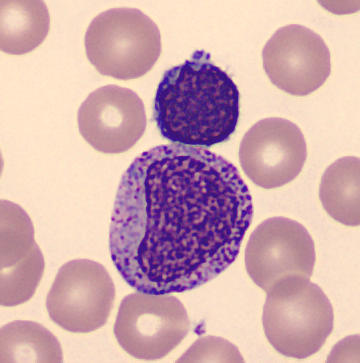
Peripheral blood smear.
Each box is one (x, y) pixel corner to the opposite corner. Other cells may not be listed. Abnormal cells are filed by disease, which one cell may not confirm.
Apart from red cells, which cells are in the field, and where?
Myelocyte: (105, 139) to (253, 294)
Lymphocyte: (148, 37) to (238, 135)